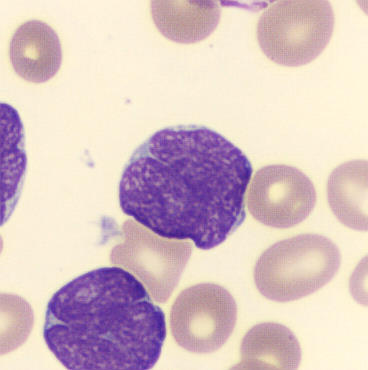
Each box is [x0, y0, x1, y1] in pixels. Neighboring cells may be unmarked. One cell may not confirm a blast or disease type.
Microscope photo of a blood film.
[40, 265, 168, 370]: mantle cell lymphoma cell
[116, 121, 255, 250]: mantle cell lymphoma cell